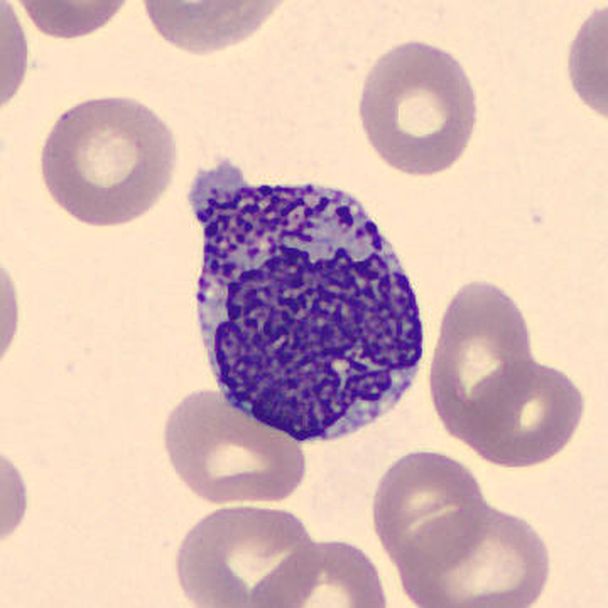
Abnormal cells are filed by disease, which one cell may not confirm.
Peripheral blood smear.
The cell is a basophil.